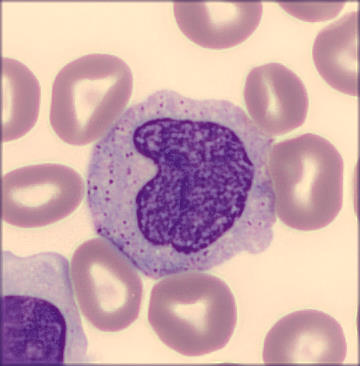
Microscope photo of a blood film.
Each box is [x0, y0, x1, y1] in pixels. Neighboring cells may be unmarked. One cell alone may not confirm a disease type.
Monocyte: [84, 86, 274, 279]